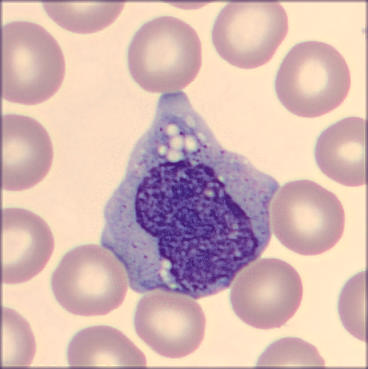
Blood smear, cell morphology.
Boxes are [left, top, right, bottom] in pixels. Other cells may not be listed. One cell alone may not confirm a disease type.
Monocyte: [97, 90, 275, 302]